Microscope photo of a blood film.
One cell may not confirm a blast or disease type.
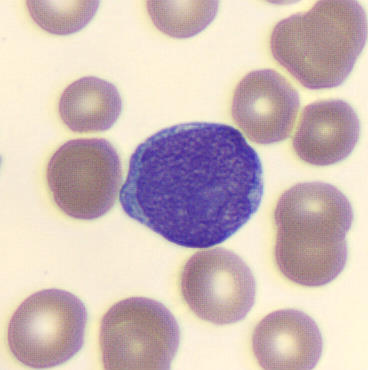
The cell is a myeloblast.